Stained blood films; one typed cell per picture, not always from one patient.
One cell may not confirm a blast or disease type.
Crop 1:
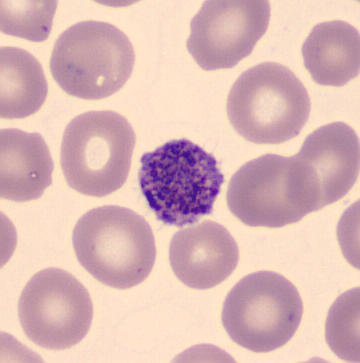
Giant platelet.
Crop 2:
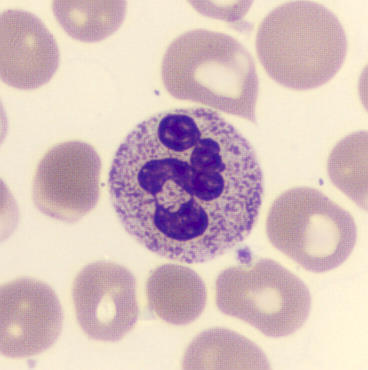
Neutrophil.
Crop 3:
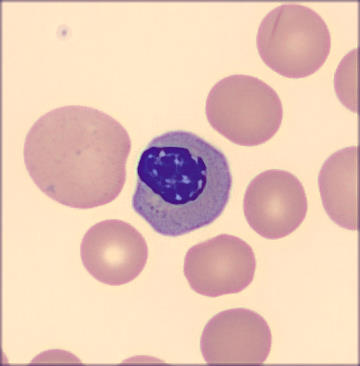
Erythroblast.